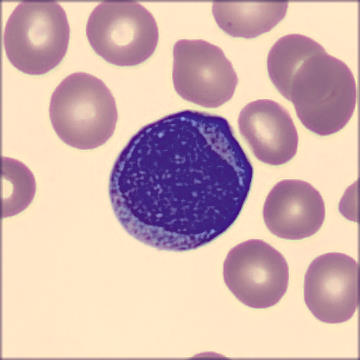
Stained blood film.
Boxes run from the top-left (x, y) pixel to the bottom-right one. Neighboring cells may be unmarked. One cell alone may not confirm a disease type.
Acute promyelocytic leukemia (AML-M3) cell: (107, 108) to (254, 254)